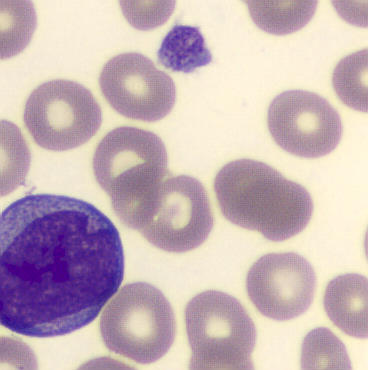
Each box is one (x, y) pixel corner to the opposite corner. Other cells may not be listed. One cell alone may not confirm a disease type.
Peripheral blood smear.
Myeloblast: (1, 189) to (125, 340)